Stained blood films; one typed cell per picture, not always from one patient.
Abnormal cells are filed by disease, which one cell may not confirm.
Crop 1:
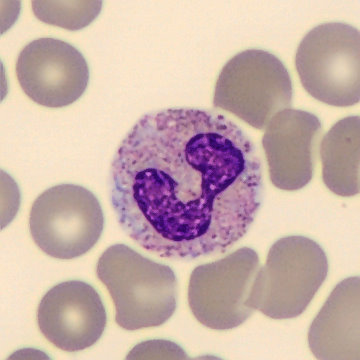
Neutrophil.
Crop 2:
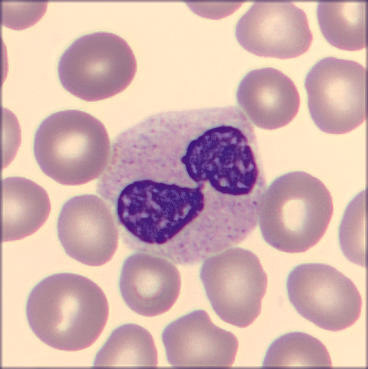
Neutrophil.